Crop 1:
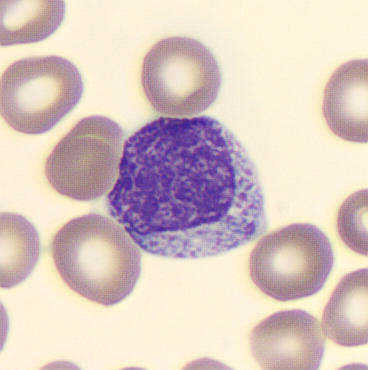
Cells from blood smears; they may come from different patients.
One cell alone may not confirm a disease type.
Myelocyte.
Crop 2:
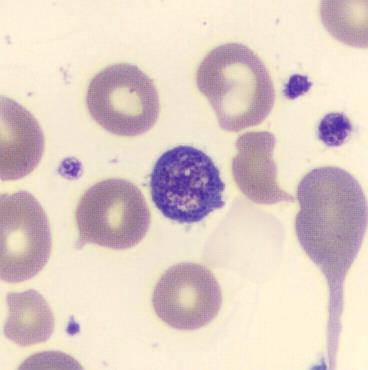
Giant platelet.